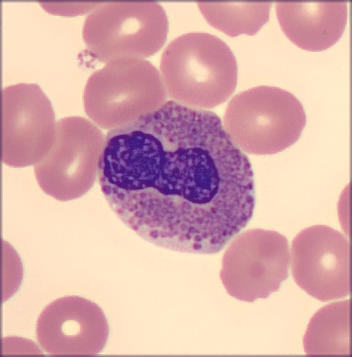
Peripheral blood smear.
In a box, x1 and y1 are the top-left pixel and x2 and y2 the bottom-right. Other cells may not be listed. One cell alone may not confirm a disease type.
Eosinophil: x1=98 y1=99 x2=257 y2=255